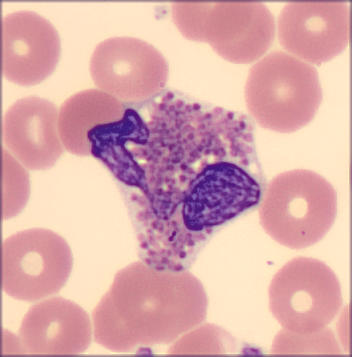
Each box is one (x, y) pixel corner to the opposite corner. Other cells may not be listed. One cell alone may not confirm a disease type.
Blood smear, cell morphology.
(92, 85) to (263, 274): eosinophil